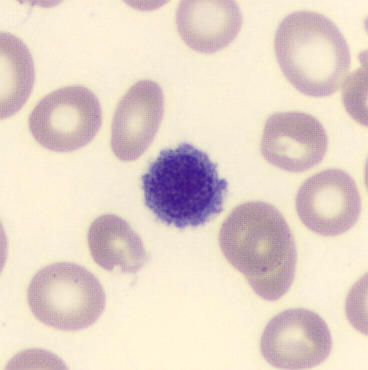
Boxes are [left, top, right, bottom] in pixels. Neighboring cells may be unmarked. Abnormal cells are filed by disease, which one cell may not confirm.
Peripheral blood smear.
[138, 139, 230, 231]: giant platelet